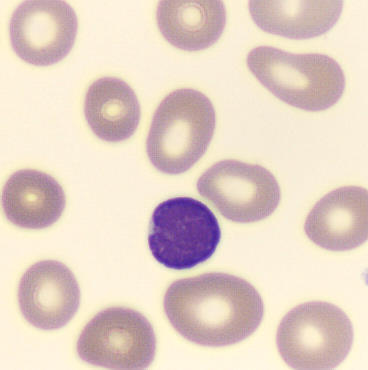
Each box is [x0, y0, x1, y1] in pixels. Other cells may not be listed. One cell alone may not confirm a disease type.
Microscope photo of a blood film.
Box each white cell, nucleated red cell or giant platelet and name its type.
Follicular lymphoma cell: [145, 193, 222, 272]